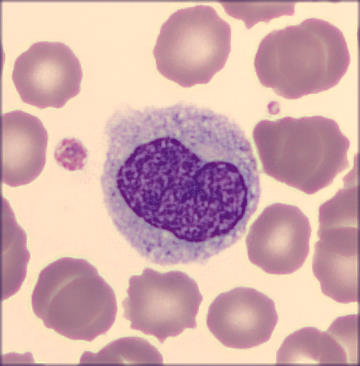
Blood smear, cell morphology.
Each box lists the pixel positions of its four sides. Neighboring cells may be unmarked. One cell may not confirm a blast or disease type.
Monocyte: left=99, top=101, right=261, bottom=267